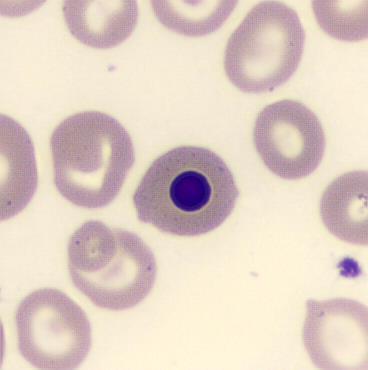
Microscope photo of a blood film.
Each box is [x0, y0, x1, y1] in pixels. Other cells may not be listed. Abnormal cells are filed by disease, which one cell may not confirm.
Erythroblast: [133, 143, 240, 238]